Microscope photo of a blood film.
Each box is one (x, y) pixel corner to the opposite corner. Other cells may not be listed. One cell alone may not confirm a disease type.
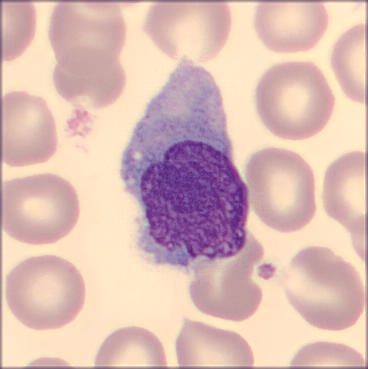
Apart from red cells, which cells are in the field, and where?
Monocyte: (118, 59) to (250, 276)